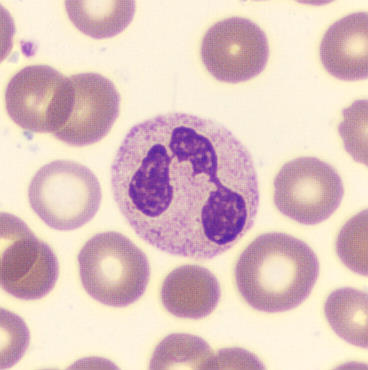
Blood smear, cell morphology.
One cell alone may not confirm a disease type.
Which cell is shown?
Neutrophil.